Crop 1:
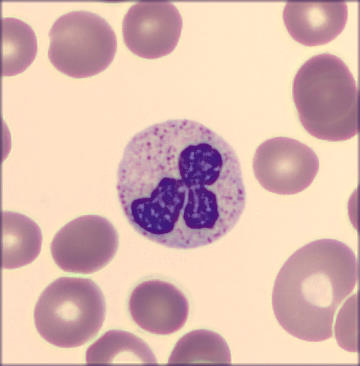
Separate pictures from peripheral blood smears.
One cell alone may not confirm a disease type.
Neutrophil.
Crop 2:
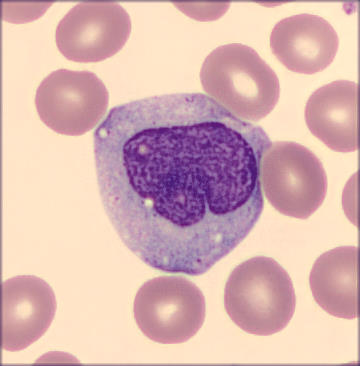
Monocyte.
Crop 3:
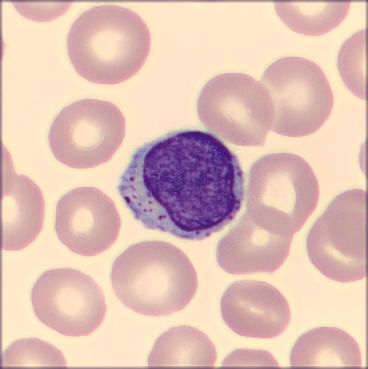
Large granular lymphocyte.